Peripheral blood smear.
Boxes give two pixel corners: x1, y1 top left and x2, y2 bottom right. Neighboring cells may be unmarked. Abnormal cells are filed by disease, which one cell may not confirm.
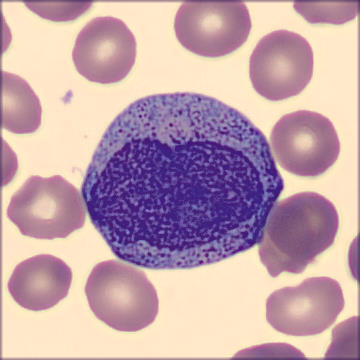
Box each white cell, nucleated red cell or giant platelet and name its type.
Acute promyelocytic leukemia (AML-M3) cell: x1=80 y1=87 x2=284 y2=272